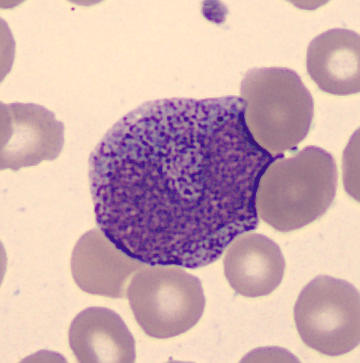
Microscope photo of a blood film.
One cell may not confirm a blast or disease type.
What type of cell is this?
The cell is a promyelocyte.